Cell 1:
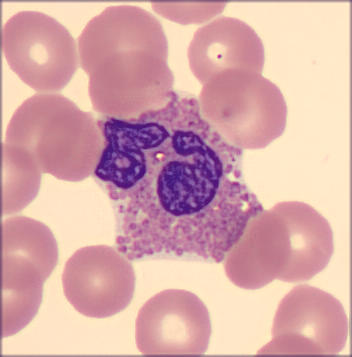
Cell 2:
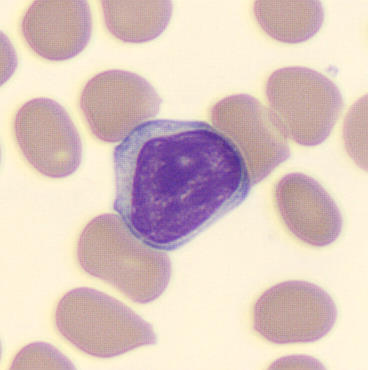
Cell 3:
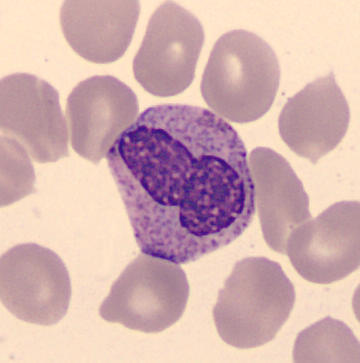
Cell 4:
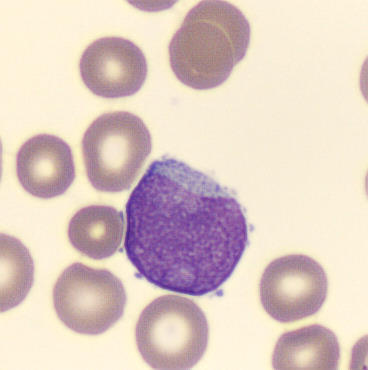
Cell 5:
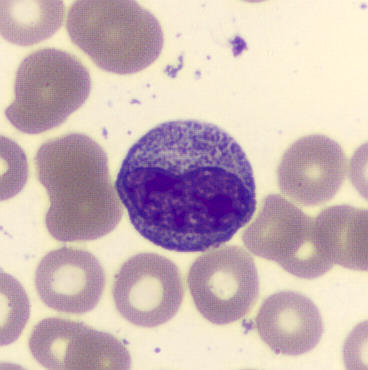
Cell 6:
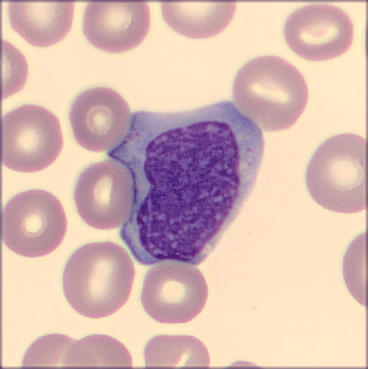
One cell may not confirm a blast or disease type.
Cells from blood smears; they may come from different patients.
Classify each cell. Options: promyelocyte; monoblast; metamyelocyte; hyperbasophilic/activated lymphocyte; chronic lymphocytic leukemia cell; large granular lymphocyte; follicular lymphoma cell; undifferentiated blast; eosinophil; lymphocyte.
Cell 1: eosinophil
Cell 2: chronic lymphocytic leukemia cell
Cell 3: metamyelocyte
Cell 4: undifferentiated blast
Cell 5: metamyelocyte
Cell 6: hyperbasophilic/activated lymphocyte